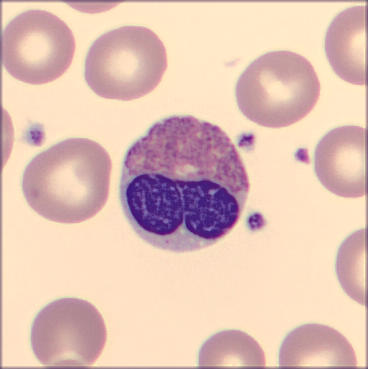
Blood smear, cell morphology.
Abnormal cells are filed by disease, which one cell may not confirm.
Cell type: eosinophil.